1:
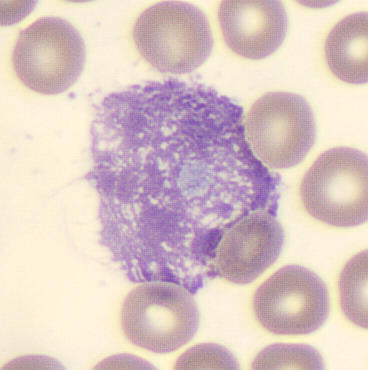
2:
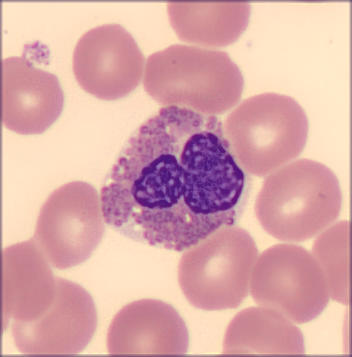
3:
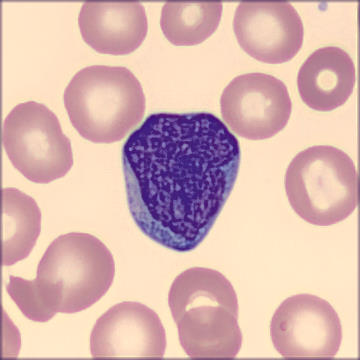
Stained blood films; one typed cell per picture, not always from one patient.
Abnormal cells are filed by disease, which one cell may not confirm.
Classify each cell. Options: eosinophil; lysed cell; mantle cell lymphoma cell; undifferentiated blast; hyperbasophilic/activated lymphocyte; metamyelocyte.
1: lysed cell
2: eosinophil
3: undifferentiated blast